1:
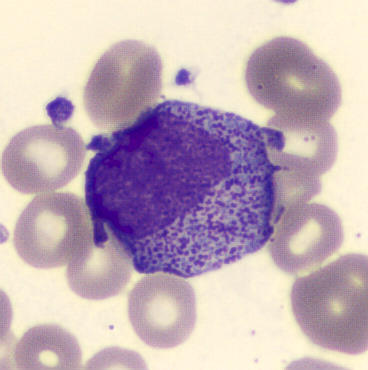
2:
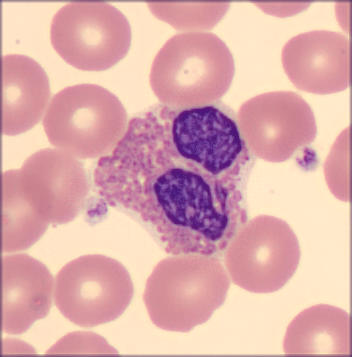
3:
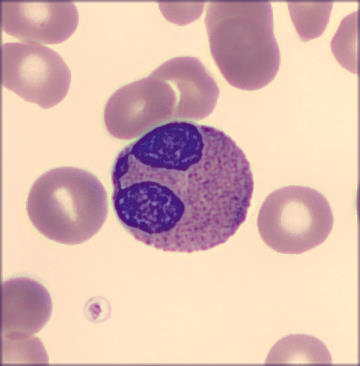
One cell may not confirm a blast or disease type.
Stained blood films; one typed cell per picture, not always from one patient.
1: promyelocyte
2: eosinophil
3: eosinophil